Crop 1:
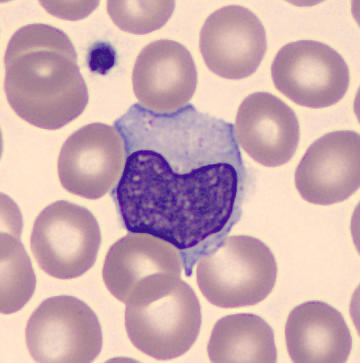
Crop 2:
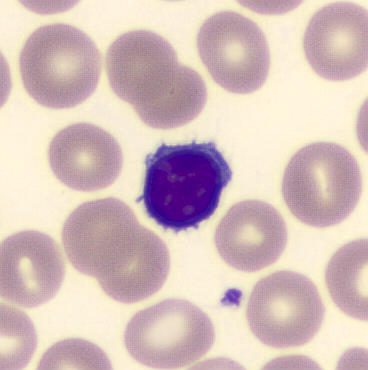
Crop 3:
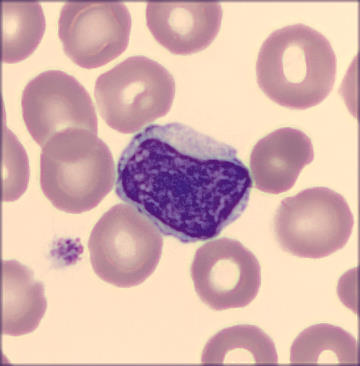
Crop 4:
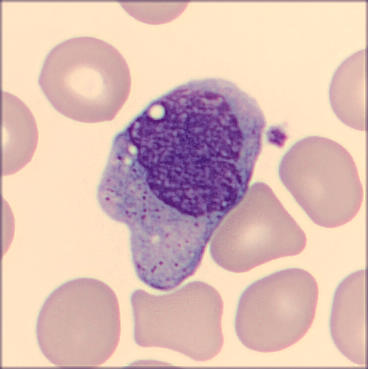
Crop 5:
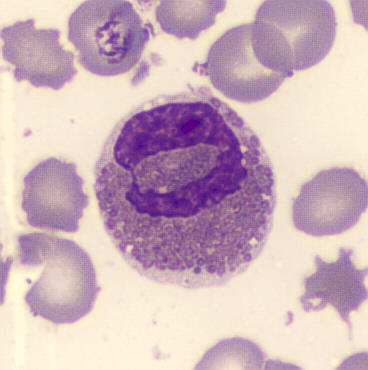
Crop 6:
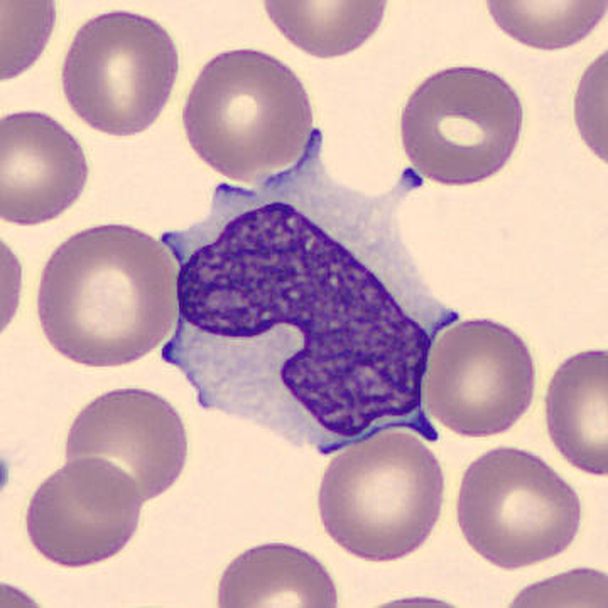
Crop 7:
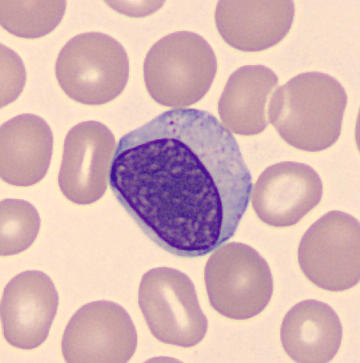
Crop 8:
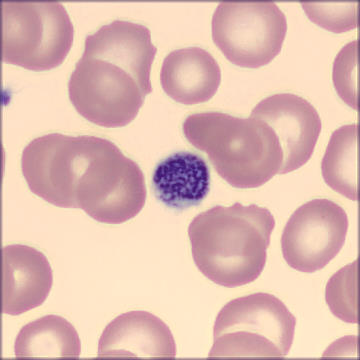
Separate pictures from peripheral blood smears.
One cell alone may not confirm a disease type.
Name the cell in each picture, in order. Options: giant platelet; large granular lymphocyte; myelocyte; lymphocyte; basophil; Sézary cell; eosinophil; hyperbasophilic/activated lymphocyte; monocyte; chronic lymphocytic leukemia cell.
Crop 1: hyperbasophilic/activated lymphocyte
Crop 2: lymphocyte
Crop 3: chronic lymphocytic leukemia cell
Crop 4: monocyte
Crop 5: eosinophil
Crop 6: monocyte
Crop 7: large granular lymphocyte
Crop 8: giant platelet